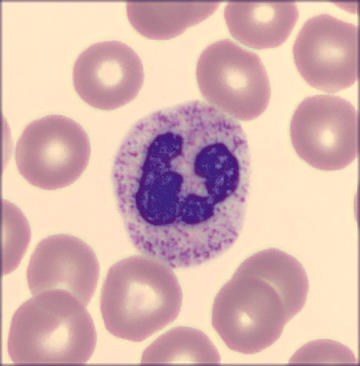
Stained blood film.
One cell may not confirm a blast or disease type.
Cell type: neutrophil.